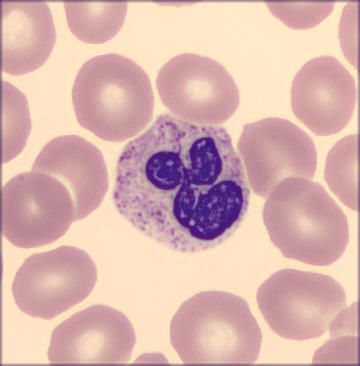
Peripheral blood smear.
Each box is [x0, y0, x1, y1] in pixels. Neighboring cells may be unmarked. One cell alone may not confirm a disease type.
Neutrophil: [110, 115, 249, 257]